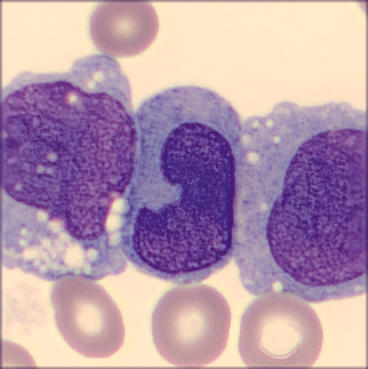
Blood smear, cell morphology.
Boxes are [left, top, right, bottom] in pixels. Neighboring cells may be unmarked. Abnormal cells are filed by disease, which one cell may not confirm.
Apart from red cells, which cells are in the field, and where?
3 cells are marked: monoblast (3).
Monoblast: [1, 56, 137, 285]
Monoblast: [104, 81, 257, 288]
Monoblast: [235, 101, 366, 304]